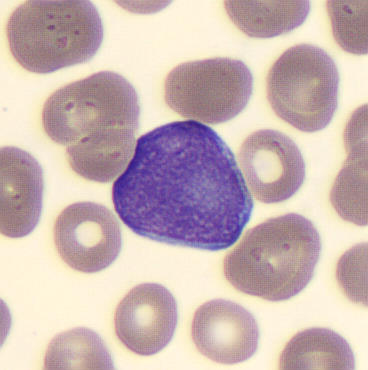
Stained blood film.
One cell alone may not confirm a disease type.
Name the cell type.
Myeloblast.